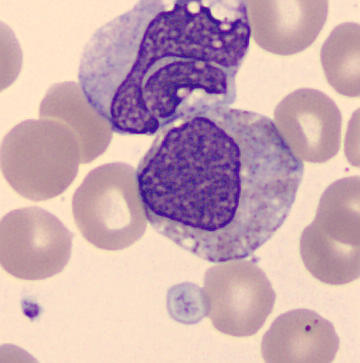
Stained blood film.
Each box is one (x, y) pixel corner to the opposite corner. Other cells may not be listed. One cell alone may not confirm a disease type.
(137, 102) to (302, 264): myelocyte